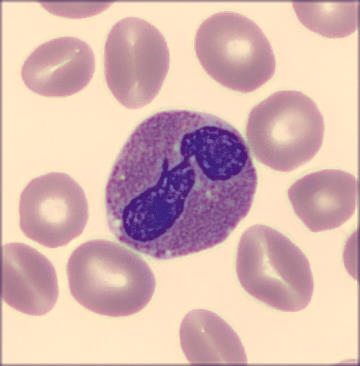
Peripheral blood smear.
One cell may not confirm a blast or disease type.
Classified as an eosinophil.